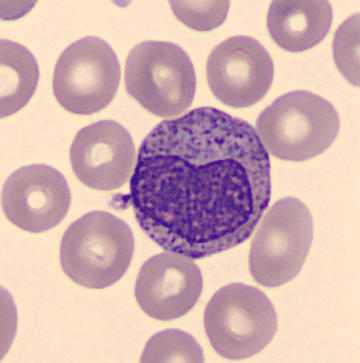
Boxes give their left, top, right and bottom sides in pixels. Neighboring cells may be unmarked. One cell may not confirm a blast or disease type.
Peripheral blood smear.
Metamyelocyte: left=129, top=106, right=272, bottom=260